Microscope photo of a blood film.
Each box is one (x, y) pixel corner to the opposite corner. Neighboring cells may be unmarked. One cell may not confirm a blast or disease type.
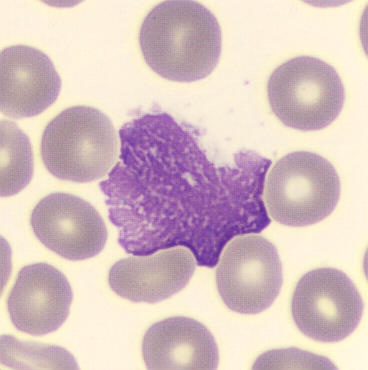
Lysed cell: (97, 107) to (271, 268)